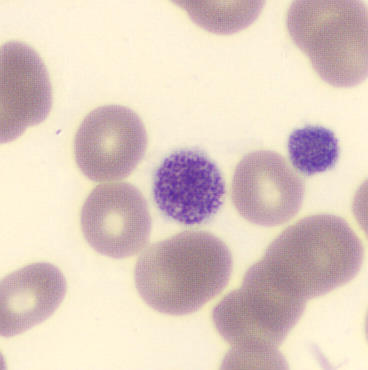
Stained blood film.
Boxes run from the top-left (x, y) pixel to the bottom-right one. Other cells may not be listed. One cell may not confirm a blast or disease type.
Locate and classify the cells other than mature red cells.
Giant platelet: (150, 146) to (228, 226)
Giant platelet: (277, 111) to (335, 181)